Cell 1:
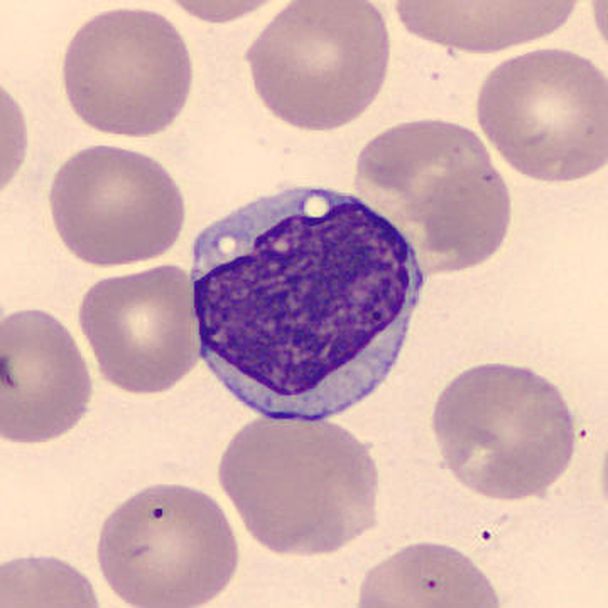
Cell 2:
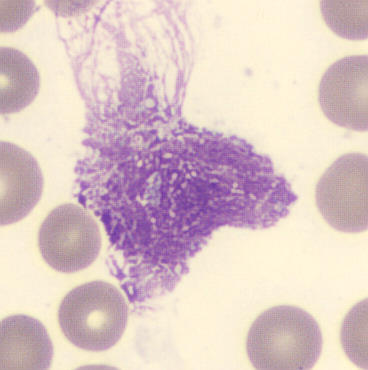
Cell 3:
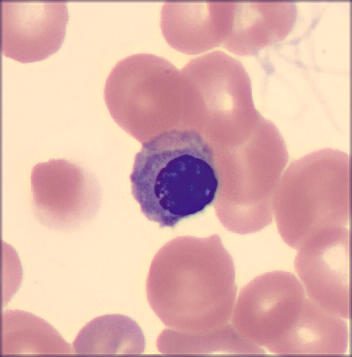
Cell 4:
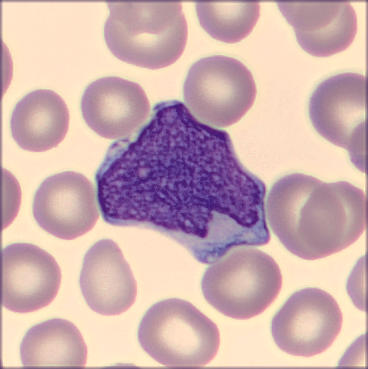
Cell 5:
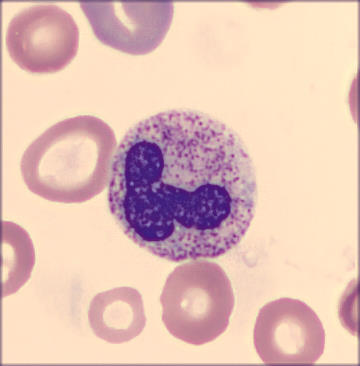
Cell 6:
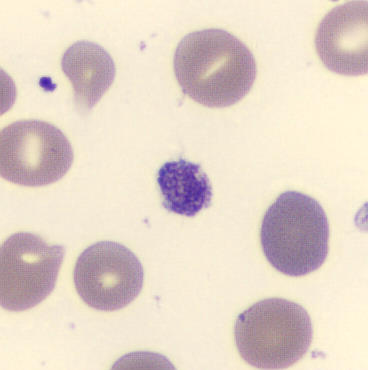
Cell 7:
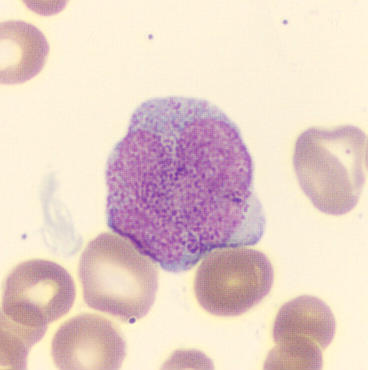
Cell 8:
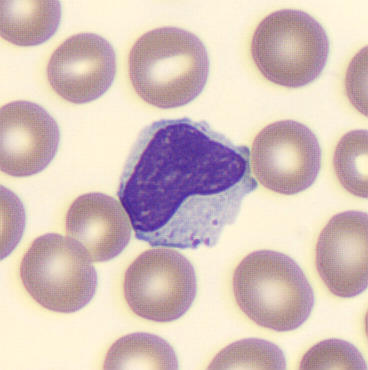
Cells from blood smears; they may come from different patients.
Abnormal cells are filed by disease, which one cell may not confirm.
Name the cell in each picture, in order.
Cell 1: marginal zone lymphoma cell
Cell 2: lysed cell
Cell 3: erythroblast
Cell 4: myeloblast
Cell 5: neutrophil
Cell 6: giant platelet
Cell 7: acute promyelocytic leukemia (AML-M3) cell
Cell 8: large granular lymphocyte